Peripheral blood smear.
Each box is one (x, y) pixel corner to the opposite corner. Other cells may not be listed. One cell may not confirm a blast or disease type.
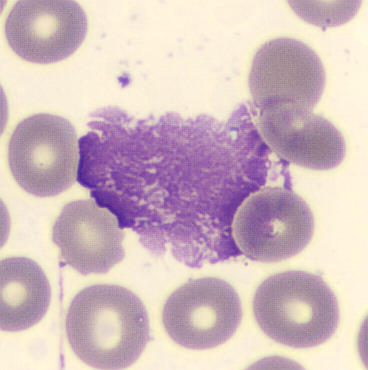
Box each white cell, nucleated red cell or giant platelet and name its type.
Lysed cell: (78, 105) to (296, 268)